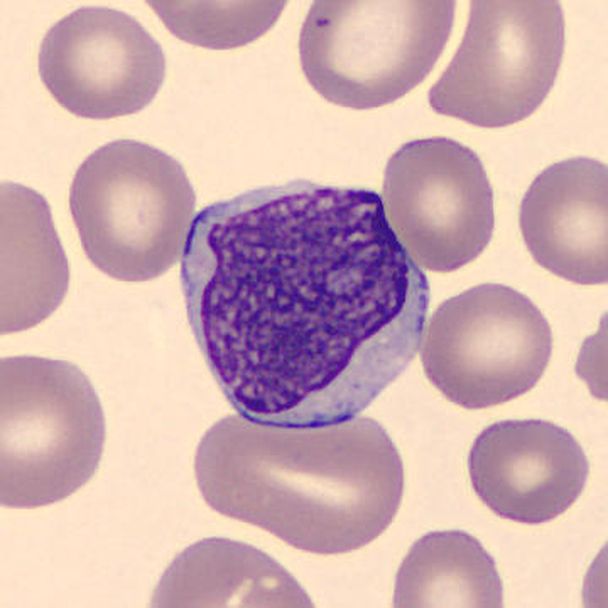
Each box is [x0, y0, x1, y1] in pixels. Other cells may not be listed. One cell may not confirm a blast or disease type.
Stained blood film.
[179, 170, 427, 431]: myeloblast